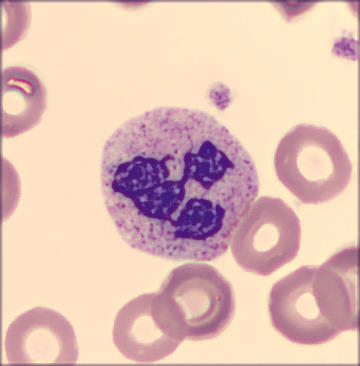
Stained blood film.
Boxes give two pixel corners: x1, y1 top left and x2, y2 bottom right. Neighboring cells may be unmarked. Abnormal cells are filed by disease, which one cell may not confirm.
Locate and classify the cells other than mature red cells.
Neutrophil: x1=98 y1=105 x2=257 y2=264